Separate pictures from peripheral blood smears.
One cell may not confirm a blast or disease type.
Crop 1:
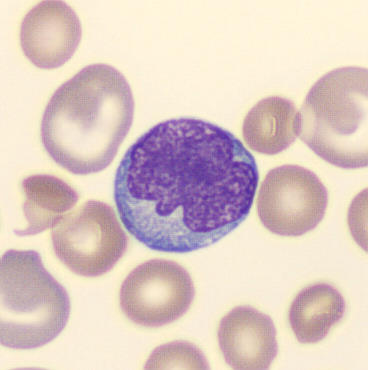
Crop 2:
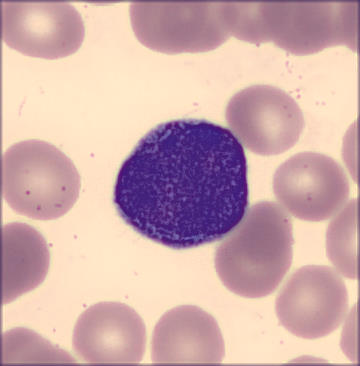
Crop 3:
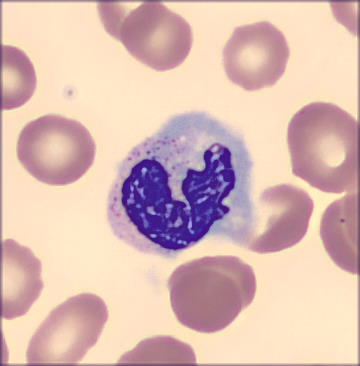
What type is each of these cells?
Crop 1: hyperbasophilic/activated lymphocyte
Crop 2: acute promyelocytic leukemia (AML-M3) cell
Crop 3: neutrophil